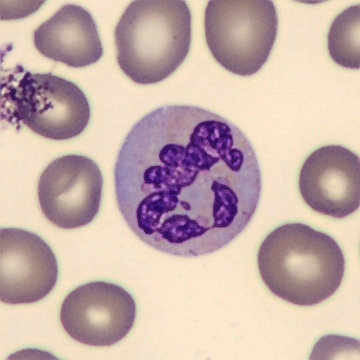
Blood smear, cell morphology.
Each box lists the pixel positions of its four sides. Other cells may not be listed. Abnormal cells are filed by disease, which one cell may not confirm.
left=110, top=103, right=265, bottom=260: neutrophil